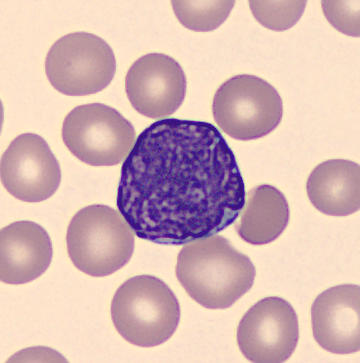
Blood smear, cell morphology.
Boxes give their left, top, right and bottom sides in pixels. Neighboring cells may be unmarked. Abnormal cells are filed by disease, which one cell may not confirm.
left=114, top=117, right=247, bottom=247: lymphoblast